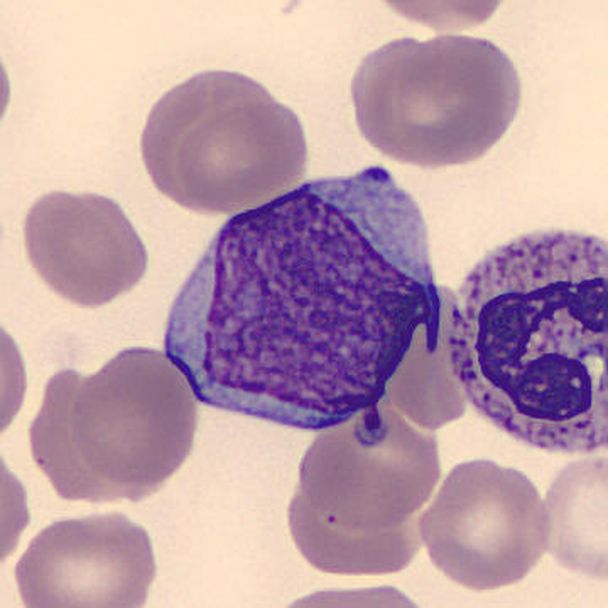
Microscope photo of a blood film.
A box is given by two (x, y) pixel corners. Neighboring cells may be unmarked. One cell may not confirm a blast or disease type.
Monoblast: (163, 168)-(437, 432)
Neutrophil: (453, 216)-(589, 448)